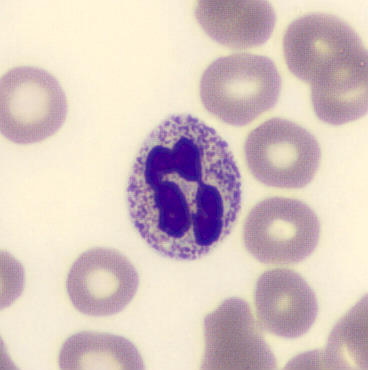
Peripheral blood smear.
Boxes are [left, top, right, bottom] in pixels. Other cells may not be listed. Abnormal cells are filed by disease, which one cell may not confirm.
Neutrophil: [124, 112, 245, 263]